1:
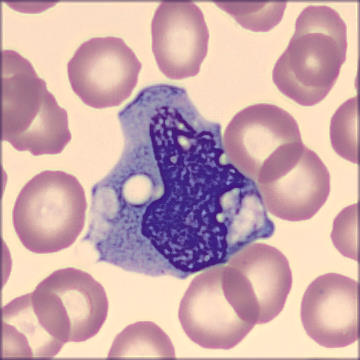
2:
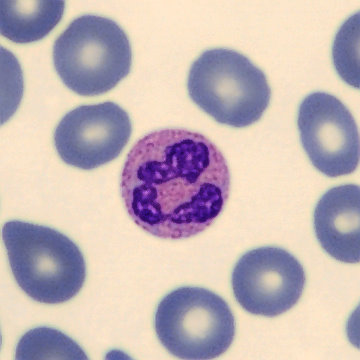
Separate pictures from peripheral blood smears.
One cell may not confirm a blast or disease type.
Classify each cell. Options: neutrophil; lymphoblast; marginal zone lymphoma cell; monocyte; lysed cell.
1: monocyte
2: neutrophil